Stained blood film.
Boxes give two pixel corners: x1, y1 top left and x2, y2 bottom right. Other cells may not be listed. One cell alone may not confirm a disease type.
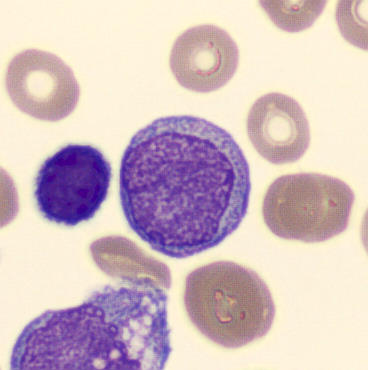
x1=31 y1=145 x2=106 y2=227: lymphocyte
x1=115 y1=111 x2=255 y2=260: monoblast